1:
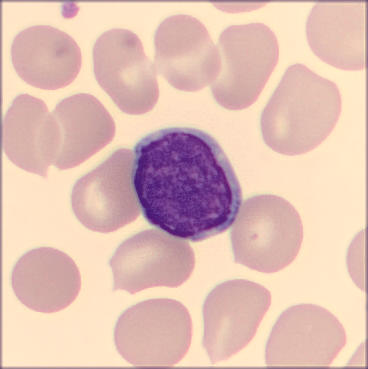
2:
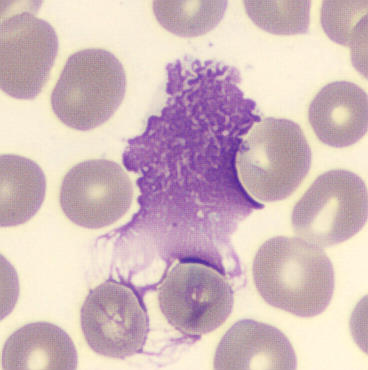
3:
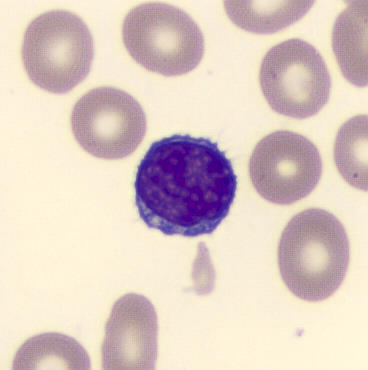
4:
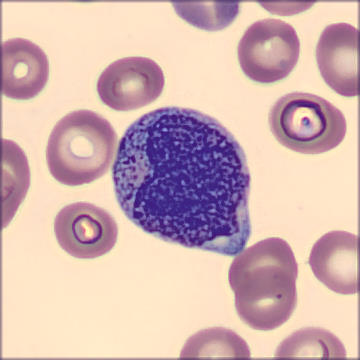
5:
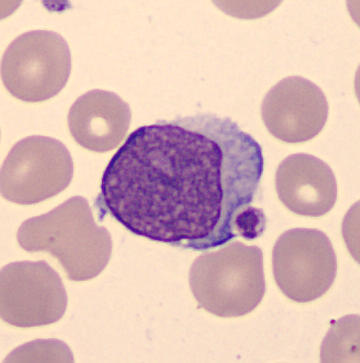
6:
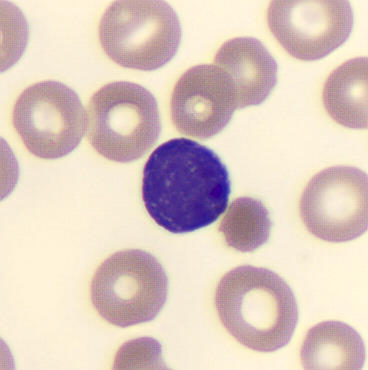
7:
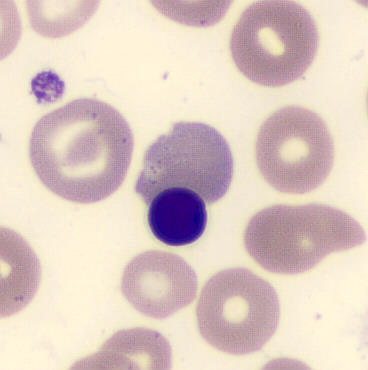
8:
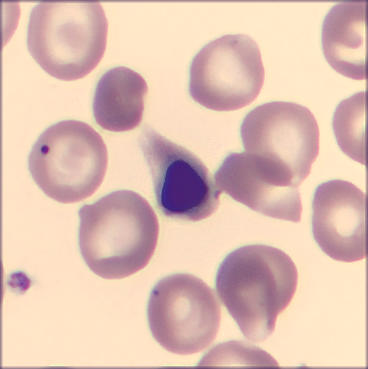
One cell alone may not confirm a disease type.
Stained blood films; one typed cell per picture, not always from one patient.
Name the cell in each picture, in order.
1: lymphocyte
2: lysed cell
3: lymphocyte
4: acute promyelocytic leukemia (AML-M3) cell
5: mantle cell lymphoma cell
6: lymphoblast
7: erythroblast
8: erythroblast